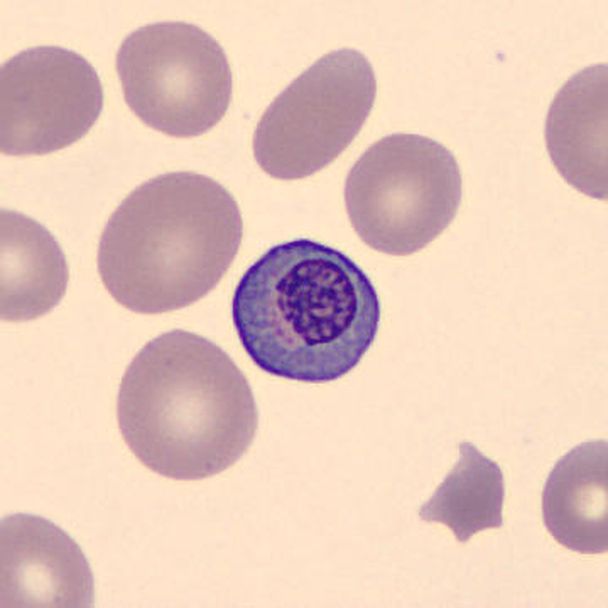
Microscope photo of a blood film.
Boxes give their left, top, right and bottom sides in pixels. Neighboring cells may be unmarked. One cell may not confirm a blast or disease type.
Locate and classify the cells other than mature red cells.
Erythroblast: left=232, top=232, right=384, bottom=384